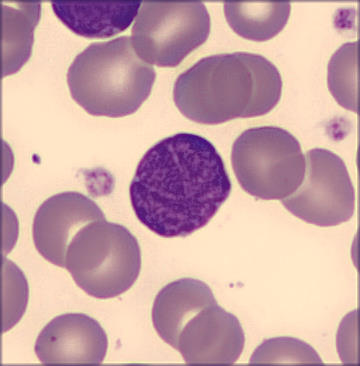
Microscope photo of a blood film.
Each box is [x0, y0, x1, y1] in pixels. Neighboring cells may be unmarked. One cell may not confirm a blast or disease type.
[127, 132, 231, 238]: follicular lymphoma cell